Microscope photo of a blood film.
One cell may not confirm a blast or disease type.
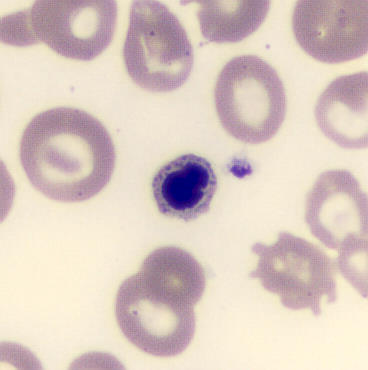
Cell type: erythroblast.